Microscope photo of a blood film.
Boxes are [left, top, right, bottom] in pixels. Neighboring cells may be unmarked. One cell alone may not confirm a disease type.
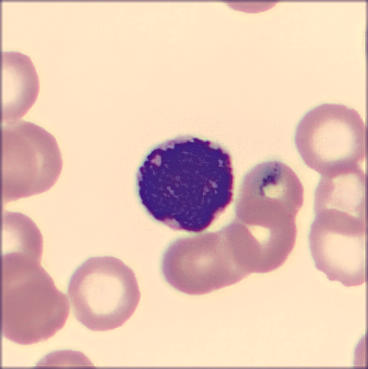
Basophil: [134, 132, 234, 231]